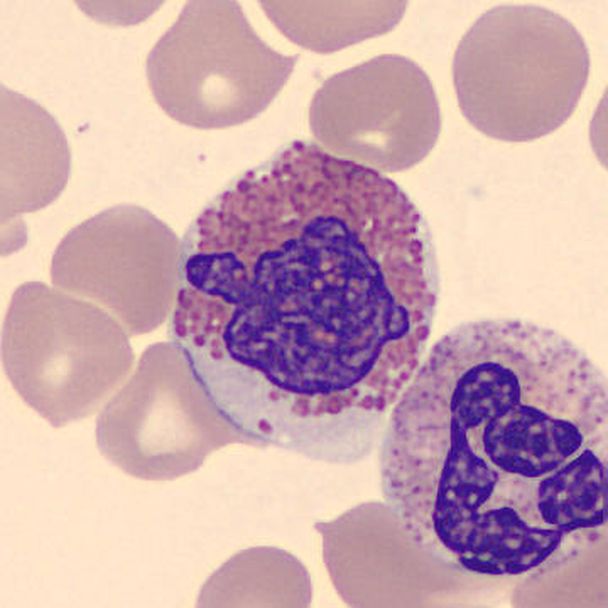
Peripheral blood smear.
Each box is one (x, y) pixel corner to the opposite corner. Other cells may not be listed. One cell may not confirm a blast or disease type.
Eosinophil: (158, 88) to (438, 436)
Neutrophil: (377, 313) to (608, 601)